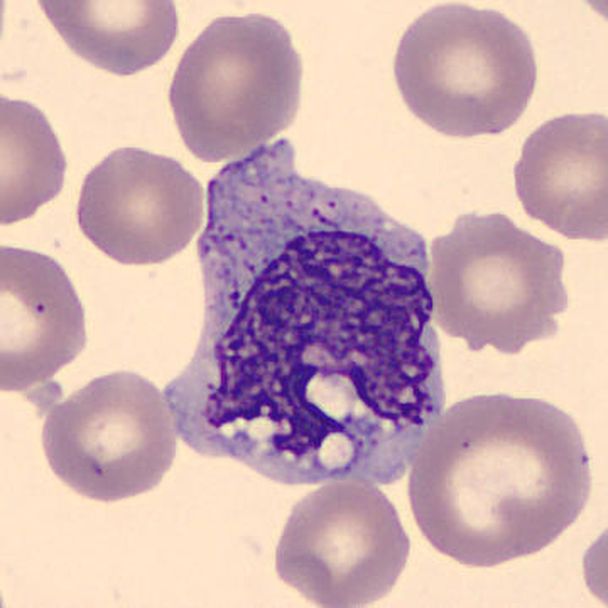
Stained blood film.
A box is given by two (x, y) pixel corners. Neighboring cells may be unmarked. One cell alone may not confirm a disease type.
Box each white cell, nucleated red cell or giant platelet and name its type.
Monocyte: (161, 135)-(444, 492)